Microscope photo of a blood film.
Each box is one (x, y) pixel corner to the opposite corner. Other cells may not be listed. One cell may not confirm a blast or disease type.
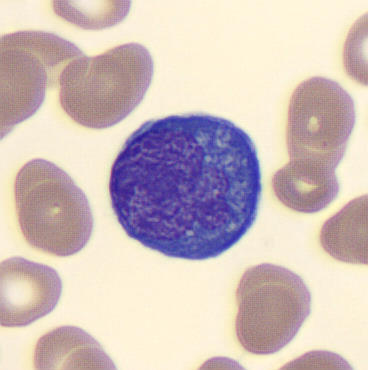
(106, 105) to (268, 262): hyperbasophilic/activated lymphocyte